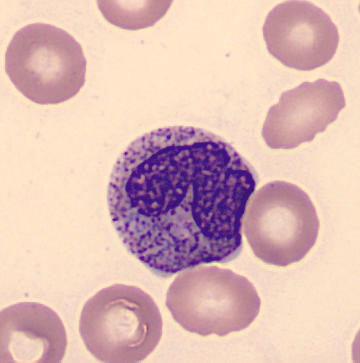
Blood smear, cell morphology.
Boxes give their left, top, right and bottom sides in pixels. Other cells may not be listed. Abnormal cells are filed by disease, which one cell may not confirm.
Metamyelocyte: left=103, top=119, right=256, bottom=280